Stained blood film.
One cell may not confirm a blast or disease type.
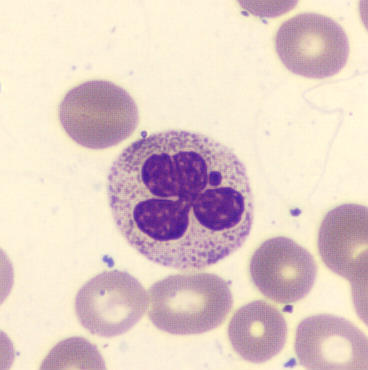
The cell is a neutrophil.